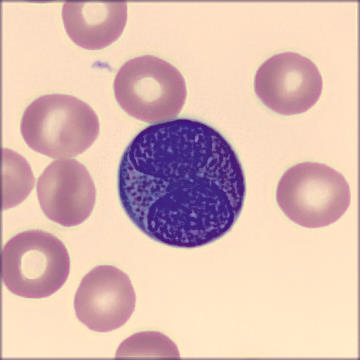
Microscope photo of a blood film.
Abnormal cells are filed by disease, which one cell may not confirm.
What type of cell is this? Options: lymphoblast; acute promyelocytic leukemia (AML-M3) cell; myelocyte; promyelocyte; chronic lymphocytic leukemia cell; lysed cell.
This is an acute promyelocytic leukemia (AML-M3) cell.